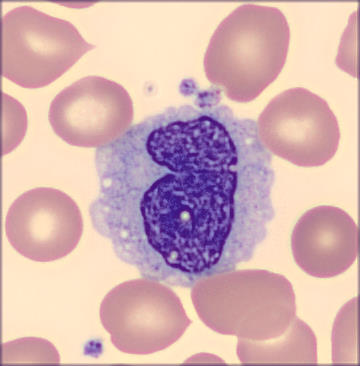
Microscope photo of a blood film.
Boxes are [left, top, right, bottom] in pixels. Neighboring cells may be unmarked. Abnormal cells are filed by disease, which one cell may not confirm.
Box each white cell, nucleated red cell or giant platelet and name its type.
Monocyte: [90, 90, 272, 290]